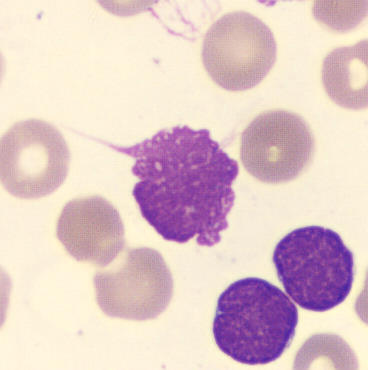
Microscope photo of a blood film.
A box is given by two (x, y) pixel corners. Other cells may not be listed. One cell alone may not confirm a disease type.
(129, 123)-(239, 247): lysed cell
(176, 283)-(285, 365): chronic lymphocytic leukemia cell
(266, 198)-(368, 297): chronic lymphocytic leukemia cell
3 cells are marked: chronic lymphocytic leukemia cell (2) and lysed cell (1).